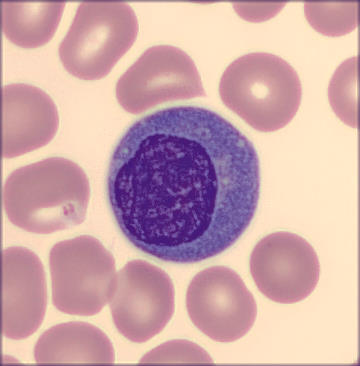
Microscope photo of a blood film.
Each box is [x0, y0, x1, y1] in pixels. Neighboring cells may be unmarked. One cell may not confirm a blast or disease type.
[103, 105, 263, 265]: hyperbasophilic/activated lymphocyte